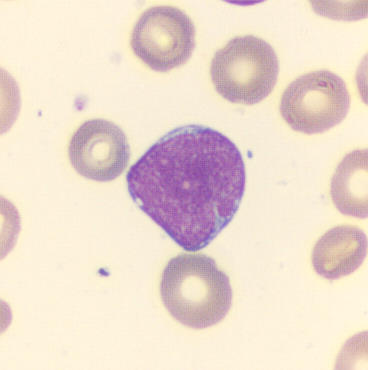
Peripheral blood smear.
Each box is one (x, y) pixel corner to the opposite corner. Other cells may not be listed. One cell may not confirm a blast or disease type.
Lymphoblast: (125, 121) to (249, 252)